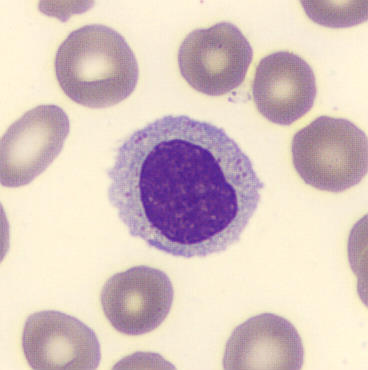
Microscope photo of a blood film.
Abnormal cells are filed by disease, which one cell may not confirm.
Classified as a large granular lymphocyte.